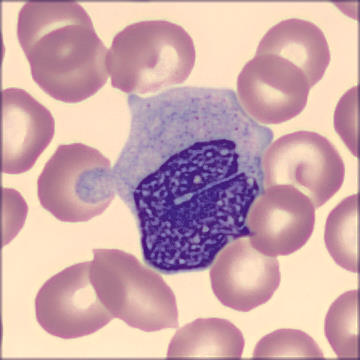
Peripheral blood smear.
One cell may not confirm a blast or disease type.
Monocyte.